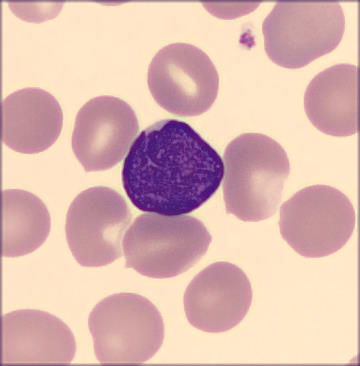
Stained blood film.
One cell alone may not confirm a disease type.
The cell is a follicular lymphoma cell.